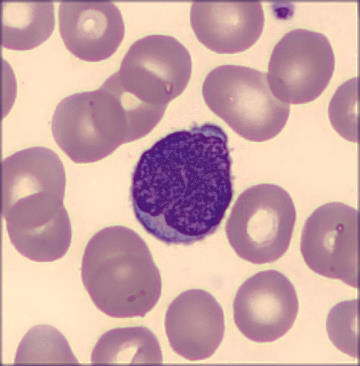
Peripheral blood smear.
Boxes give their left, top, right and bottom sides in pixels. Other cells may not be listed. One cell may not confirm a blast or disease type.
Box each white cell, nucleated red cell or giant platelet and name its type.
Sézary cell: left=128, top=121, right=235, bottom=246